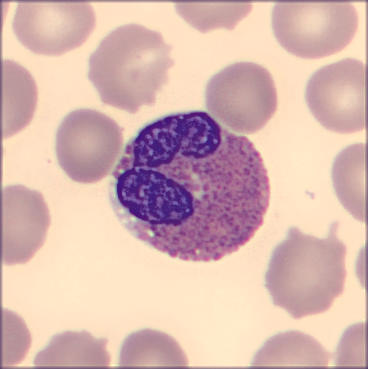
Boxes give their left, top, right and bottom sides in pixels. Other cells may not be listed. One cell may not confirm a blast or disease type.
Stained blood film.
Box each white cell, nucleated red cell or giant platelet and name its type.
Eosinophil: left=107, top=108, right=271, bottom=264